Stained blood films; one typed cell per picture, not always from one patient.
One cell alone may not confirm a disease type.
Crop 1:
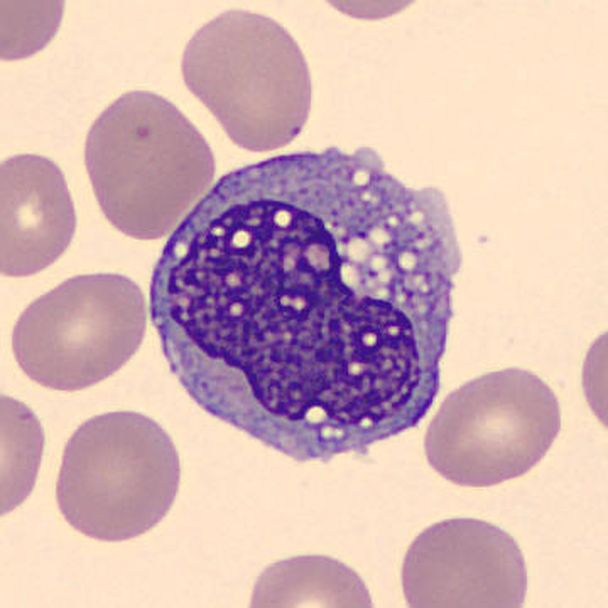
Monoblast.
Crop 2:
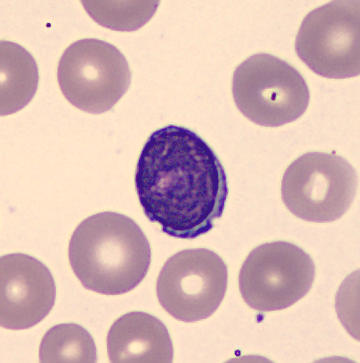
Chronic lymphocytic leukemia cell.
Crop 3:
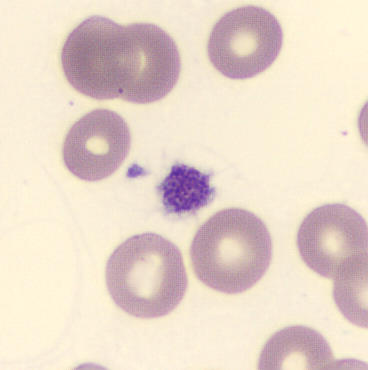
Giant platelet.
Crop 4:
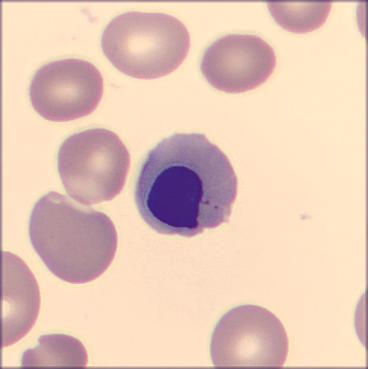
Erythroblast.
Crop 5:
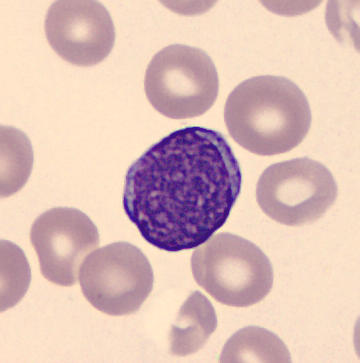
Lymphoblast.
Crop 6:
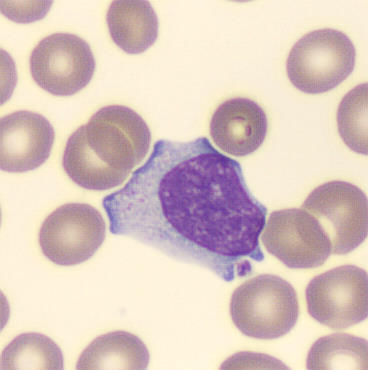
Hyperbasophilic/activated lymphocyte.
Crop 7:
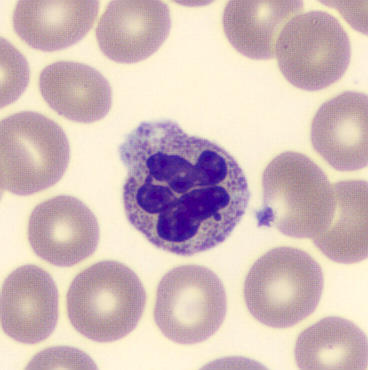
Neutrophil.
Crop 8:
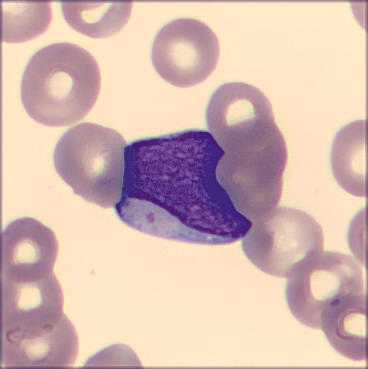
Myeloblast.